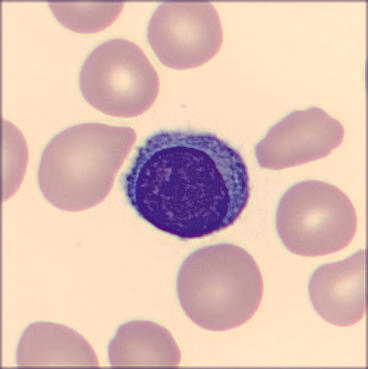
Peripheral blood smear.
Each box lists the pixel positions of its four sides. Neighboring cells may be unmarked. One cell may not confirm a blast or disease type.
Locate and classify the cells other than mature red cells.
Lymphocyte: left=123, top=123, right=251, bottom=240